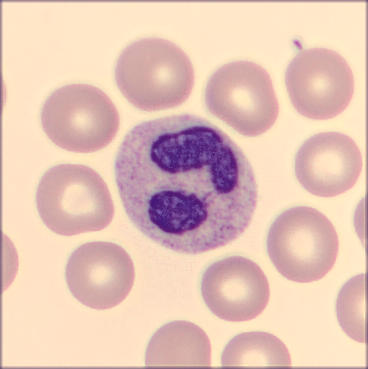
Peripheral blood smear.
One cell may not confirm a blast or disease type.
This is a neutrophil.